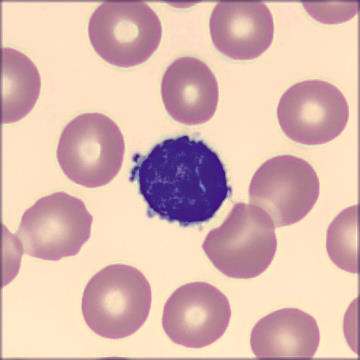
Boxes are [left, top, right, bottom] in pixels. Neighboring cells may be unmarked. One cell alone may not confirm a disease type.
Microscope photo of a blood film.
Chronic lymphocytic leukemia cell: [136, 131, 231, 227]